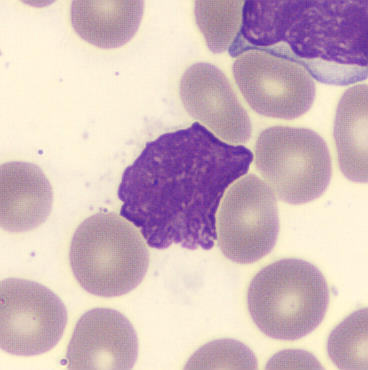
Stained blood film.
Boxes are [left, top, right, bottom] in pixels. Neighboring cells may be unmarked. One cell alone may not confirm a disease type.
[117, 122, 253, 251]: lysed cell